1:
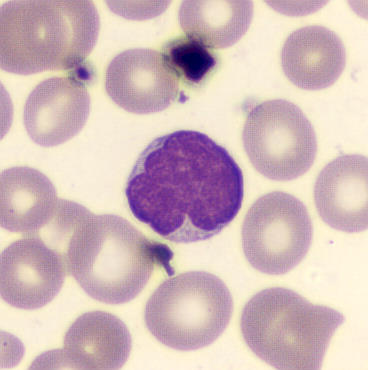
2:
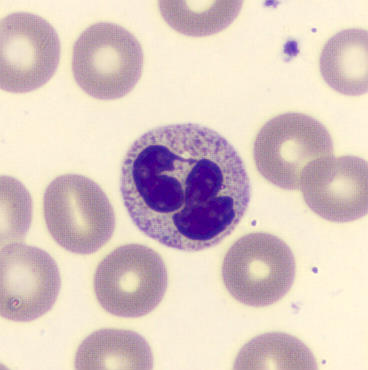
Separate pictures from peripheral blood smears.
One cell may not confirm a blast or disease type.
1: mantle cell lymphoma cell
2: neutrophil